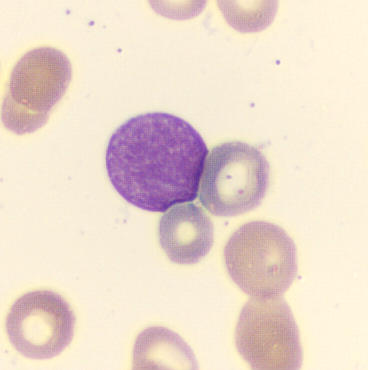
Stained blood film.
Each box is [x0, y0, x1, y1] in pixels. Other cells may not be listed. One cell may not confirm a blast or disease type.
[102, 107, 208, 213]: lymphoblast